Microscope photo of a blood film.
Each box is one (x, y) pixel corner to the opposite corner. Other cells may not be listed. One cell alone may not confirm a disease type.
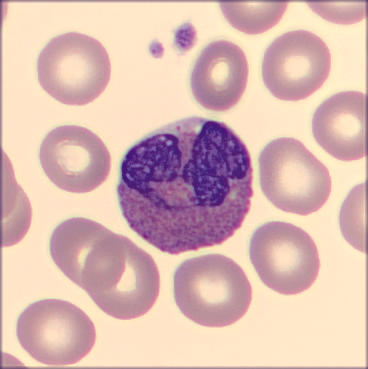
Eosinophil: (114, 116) to (256, 257)